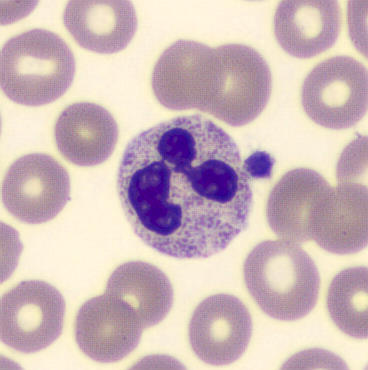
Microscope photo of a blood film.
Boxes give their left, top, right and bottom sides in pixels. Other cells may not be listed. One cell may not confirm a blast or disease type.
left=115, top=113, right=256, bottom=262: neutrophil